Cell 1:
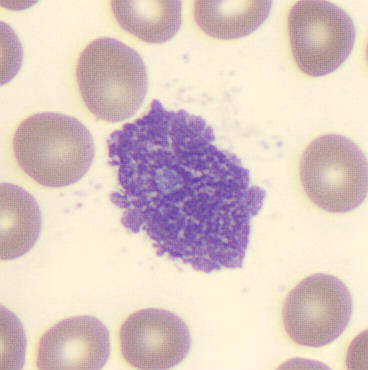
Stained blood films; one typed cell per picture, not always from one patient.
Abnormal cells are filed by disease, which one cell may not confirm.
Lysed cell.
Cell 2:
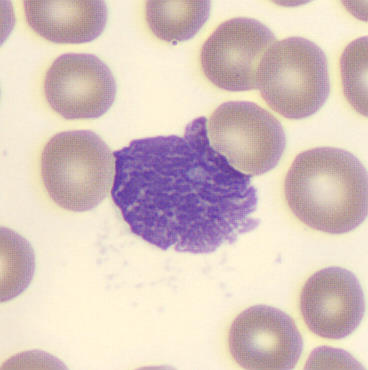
Lysed cell.